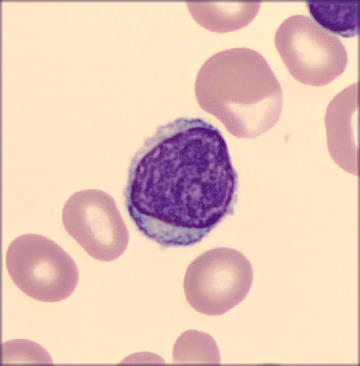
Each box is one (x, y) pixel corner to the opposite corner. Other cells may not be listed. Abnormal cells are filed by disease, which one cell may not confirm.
Microscope photo of a blood film.
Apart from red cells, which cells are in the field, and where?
Chronic lymphocytic leukemia cell: (123, 115) to (238, 247)
Chronic lymphocytic leukemia cell: (301, 0) to (358, 38)